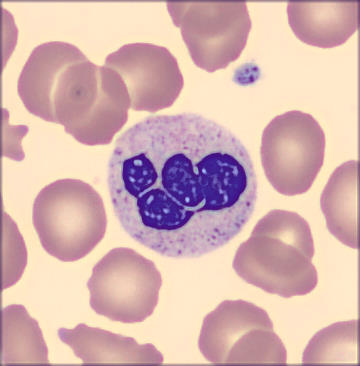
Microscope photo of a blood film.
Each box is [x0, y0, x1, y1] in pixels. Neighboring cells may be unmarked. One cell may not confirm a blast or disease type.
[106, 112, 259, 262]: neutrophil